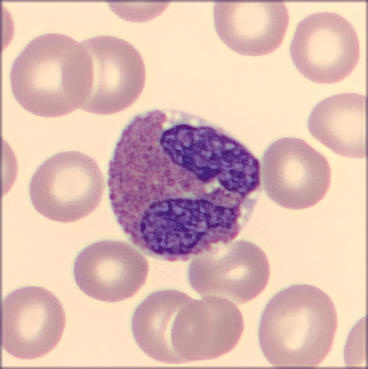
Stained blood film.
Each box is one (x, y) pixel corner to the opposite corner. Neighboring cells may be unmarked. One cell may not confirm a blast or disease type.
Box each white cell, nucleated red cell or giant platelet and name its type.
Eosinophil: (104, 104) to (261, 262)